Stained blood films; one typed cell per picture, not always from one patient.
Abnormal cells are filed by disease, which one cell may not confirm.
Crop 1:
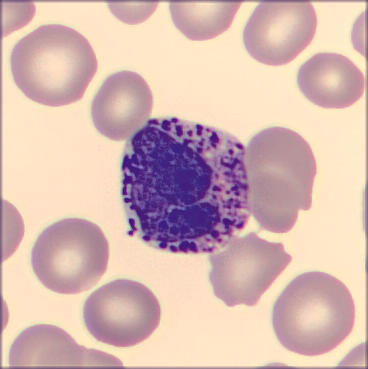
Basophil.
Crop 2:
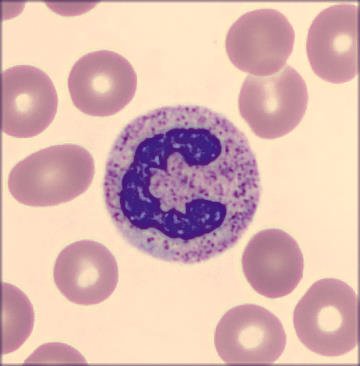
Neutrophil.
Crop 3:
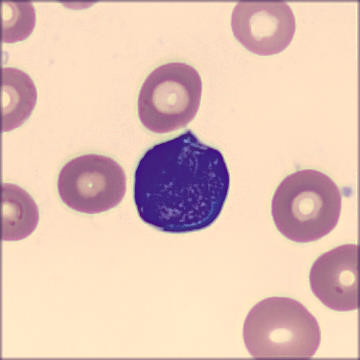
Lymphoblast.
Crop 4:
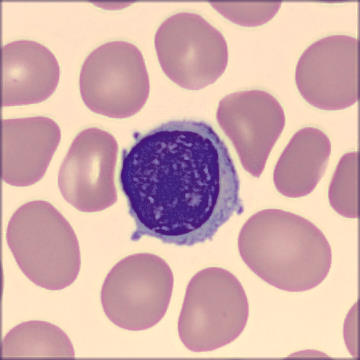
Chronic lymphocytic leukemia cell.